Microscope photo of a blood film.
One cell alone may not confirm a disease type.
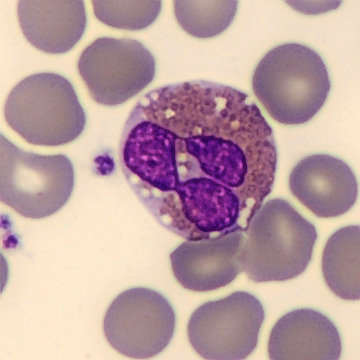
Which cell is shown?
The cell is an eosinophil.